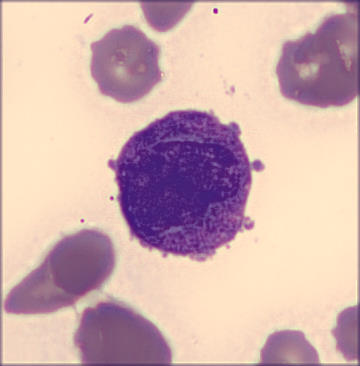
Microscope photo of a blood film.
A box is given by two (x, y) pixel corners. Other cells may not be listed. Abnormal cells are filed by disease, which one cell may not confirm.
(111, 107)-(254, 262): acute promyelocytic leukemia (AML-M3) cell